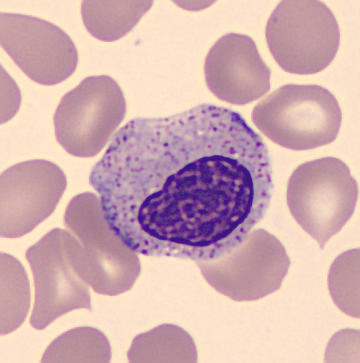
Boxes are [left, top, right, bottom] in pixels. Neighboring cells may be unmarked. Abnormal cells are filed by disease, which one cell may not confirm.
Microscope photo of a blood film.
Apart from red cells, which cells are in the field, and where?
Myelocyte: [89, 100, 274, 261]